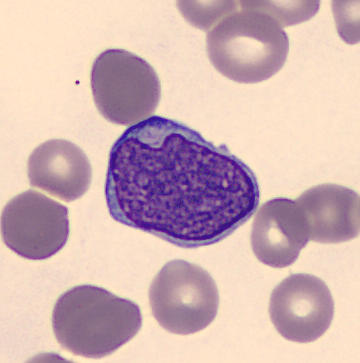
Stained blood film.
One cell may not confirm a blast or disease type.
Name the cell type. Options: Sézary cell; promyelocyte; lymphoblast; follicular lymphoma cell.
Lymphoblast.